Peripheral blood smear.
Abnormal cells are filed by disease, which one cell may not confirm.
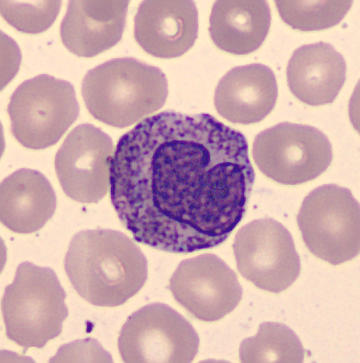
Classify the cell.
Metamyelocyte.